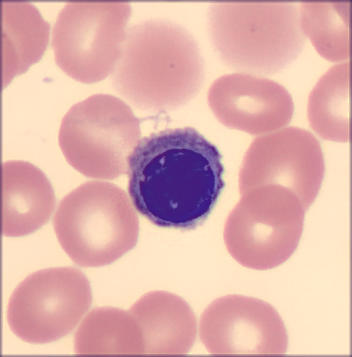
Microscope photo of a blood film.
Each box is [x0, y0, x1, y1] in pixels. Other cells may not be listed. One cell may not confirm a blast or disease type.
Erythroblast: [127, 126, 226, 230]